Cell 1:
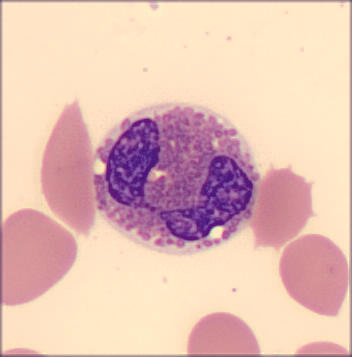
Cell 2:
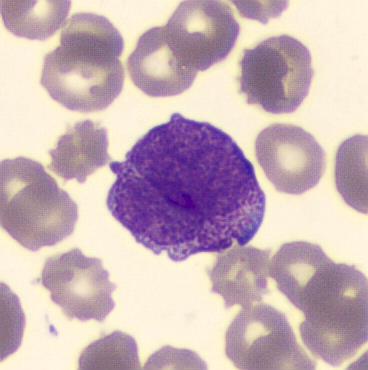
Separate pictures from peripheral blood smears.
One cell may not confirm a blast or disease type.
Cell 1: eosinophil
Cell 2: acute promyelocytic leukemia (AML-M3) cell